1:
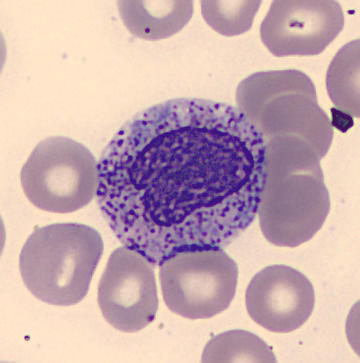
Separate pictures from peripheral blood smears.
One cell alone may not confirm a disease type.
Metamyelocyte.
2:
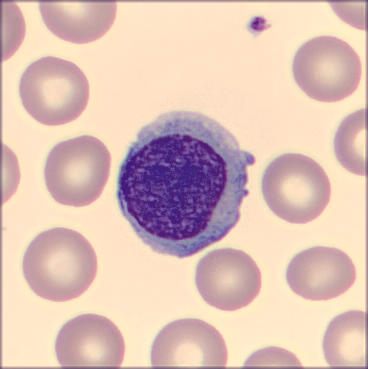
Chronic lymphocytic leukemia cell.
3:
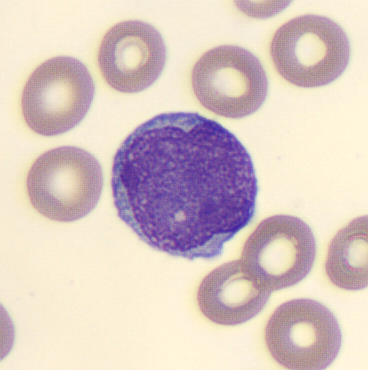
Myeloblast.